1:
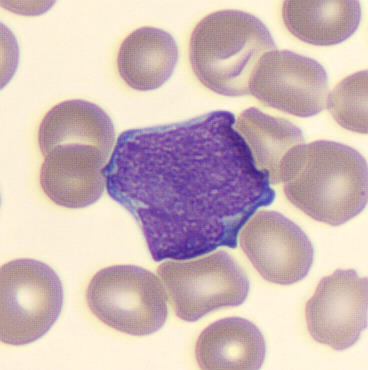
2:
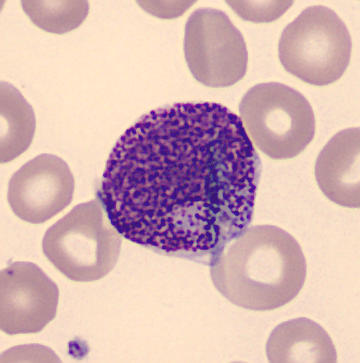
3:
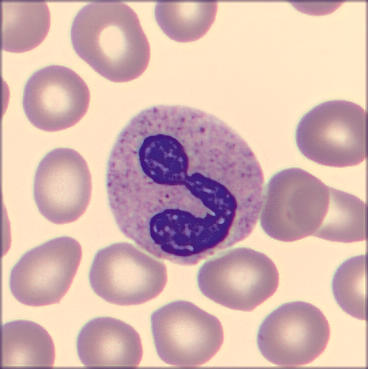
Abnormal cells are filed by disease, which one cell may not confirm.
Separate pictures from peripheral blood smears.
1: myeloblast
2: promyelocyte
3: neutrophil